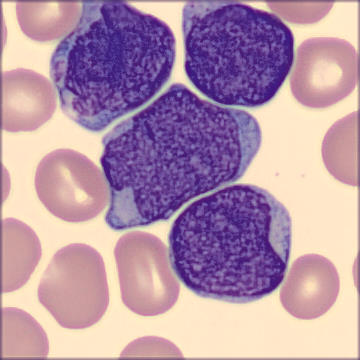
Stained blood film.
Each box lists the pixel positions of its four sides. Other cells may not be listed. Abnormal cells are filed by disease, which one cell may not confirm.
Undifferentiated blast: left=50, top=1, right=177, bottom=132
Undifferentiated blast: left=98, top=83, right=261, bottom=228
Undifferentiated blast: left=167, top=185, right=291, bottom=305
Undifferentiated blast: left=182, top=1, right=294, bottom=109
4 cells are marked: undifferentiated blast (4).